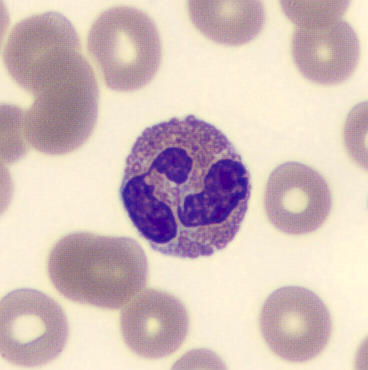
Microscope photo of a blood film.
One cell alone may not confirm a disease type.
Eosinophil.